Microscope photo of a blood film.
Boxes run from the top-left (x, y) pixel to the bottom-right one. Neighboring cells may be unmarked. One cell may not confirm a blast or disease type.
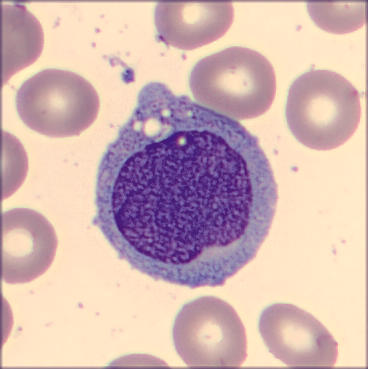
Monoblast: (91, 84) to (274, 292)